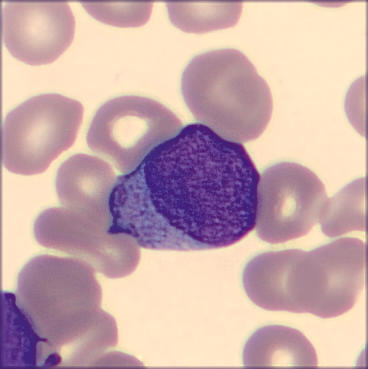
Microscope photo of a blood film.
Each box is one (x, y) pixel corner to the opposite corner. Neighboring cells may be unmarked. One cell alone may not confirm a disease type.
(107, 121) to (262, 252): myeloblast